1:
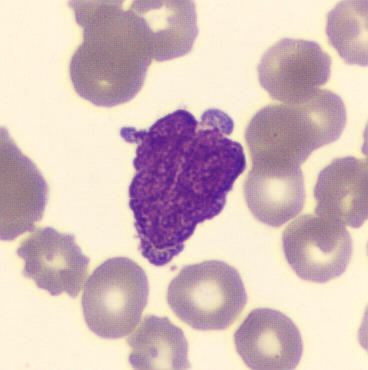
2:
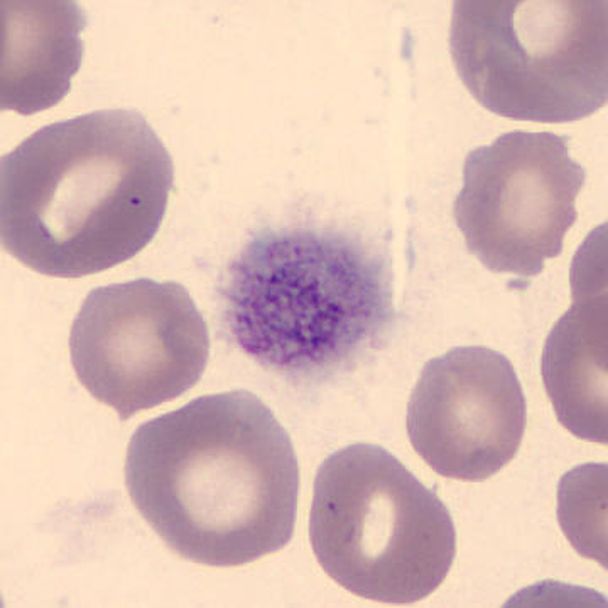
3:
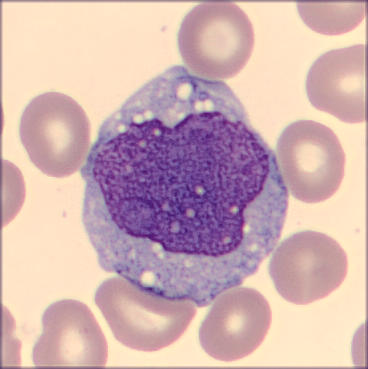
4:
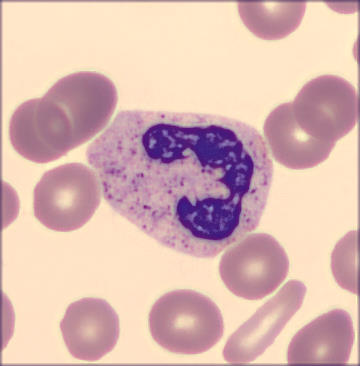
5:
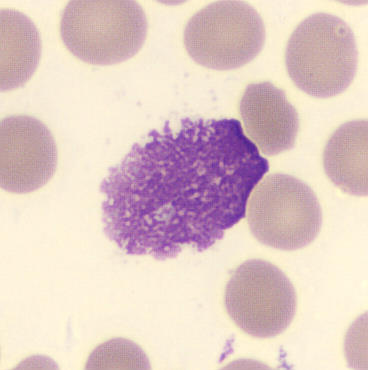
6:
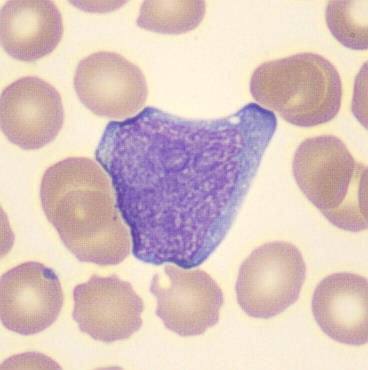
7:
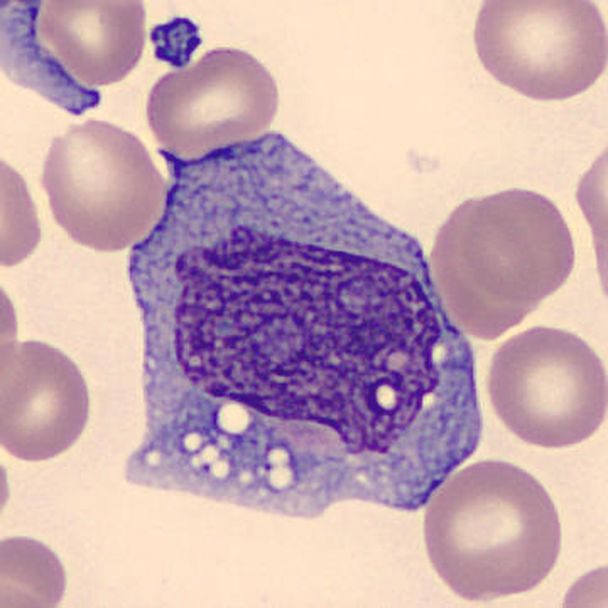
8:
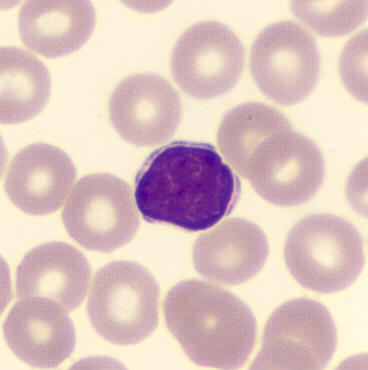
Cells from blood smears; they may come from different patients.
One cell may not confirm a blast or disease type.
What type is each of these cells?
1: acute promyelocytic leukemia (AML-M3) cell
2: giant platelet
3: monoblast
4: neutrophil
5: lysed cell
6: undifferentiated blast
7: myeloblast
8: follicular lymphoma cell